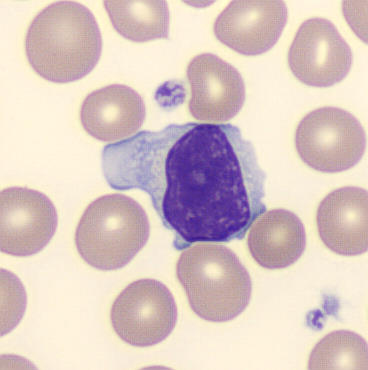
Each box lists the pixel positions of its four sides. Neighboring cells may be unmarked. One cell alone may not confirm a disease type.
Microscope photo of a blood film.
Hyperbasophilic/activated lymphocyte: left=104, top=119, right=269, bottom=247